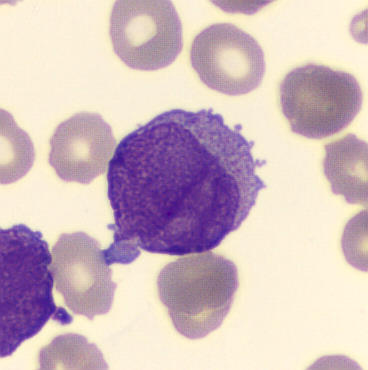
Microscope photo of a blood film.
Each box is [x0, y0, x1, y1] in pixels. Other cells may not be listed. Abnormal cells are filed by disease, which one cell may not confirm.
[104, 103, 265, 256]: acute promyelocytic leukemia (AML-M3) cell